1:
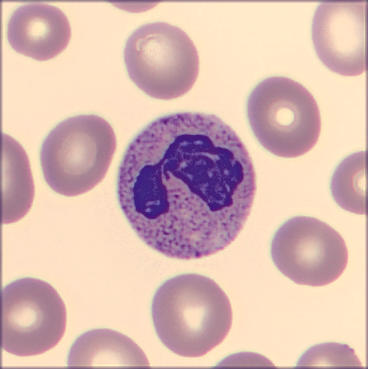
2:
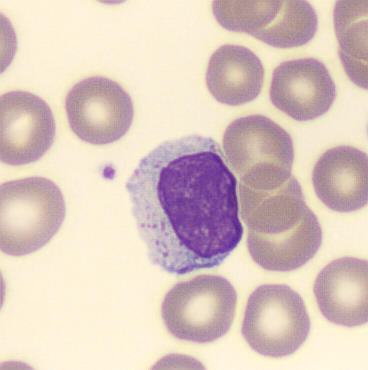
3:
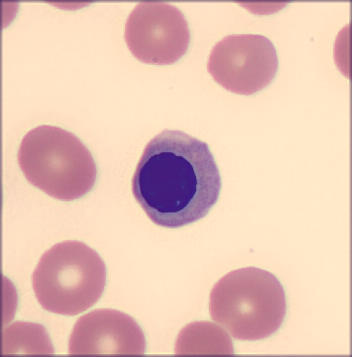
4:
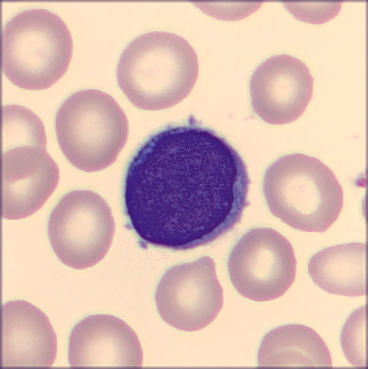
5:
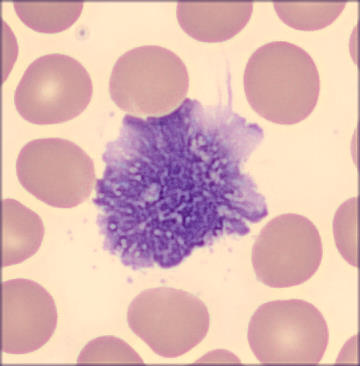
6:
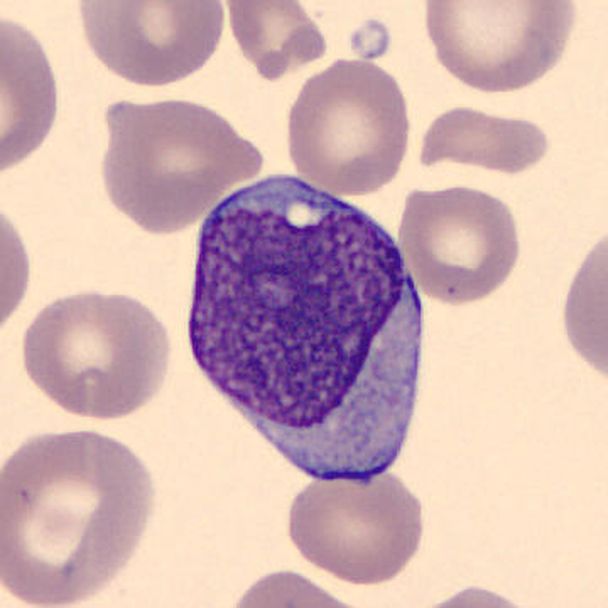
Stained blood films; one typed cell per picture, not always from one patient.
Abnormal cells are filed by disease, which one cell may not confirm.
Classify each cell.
1: neutrophil
2: large granular lymphocyte
3: erythroblast
4: Sézary cell
5: lysed cell
6: myeloblast